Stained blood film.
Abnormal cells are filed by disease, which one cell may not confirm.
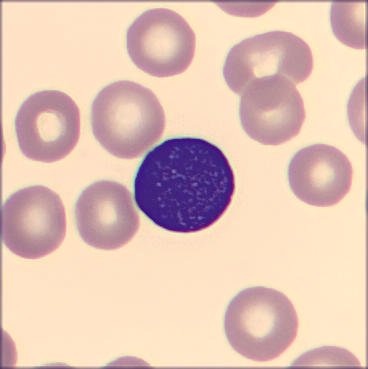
Cell type: lymphoblast.